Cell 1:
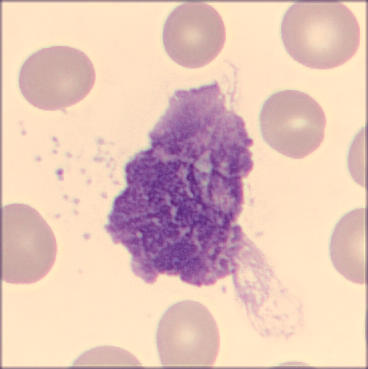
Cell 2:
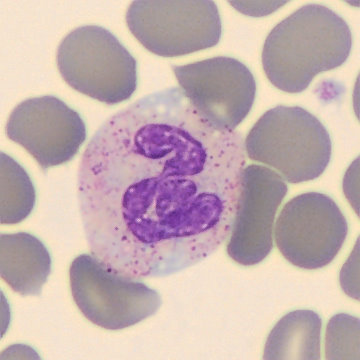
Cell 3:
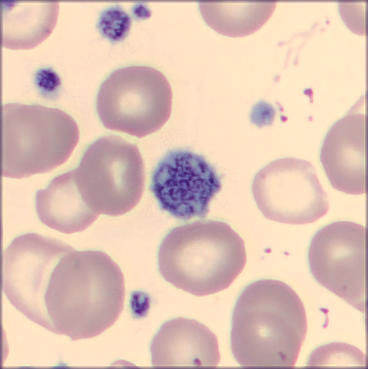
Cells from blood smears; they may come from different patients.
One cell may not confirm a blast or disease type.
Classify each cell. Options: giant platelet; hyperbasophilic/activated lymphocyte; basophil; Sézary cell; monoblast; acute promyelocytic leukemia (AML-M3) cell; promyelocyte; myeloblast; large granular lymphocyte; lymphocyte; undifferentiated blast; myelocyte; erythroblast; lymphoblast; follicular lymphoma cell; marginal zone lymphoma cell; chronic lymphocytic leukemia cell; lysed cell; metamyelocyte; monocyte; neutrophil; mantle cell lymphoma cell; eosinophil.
Cell 1: lysed cell
Cell 2: neutrophil
Cell 3: giant platelet